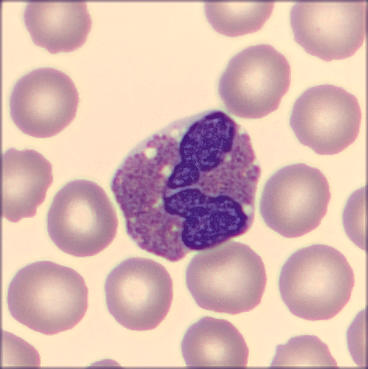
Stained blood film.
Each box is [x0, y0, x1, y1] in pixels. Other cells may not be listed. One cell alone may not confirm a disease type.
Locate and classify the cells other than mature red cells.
Eosinophil: [110, 108, 261, 262]